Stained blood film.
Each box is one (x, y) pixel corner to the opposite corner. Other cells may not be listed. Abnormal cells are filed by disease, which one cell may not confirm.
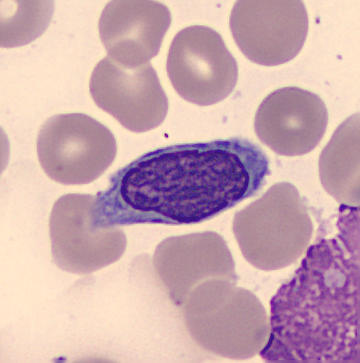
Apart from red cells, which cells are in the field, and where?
Chronic lymphocytic leukemia cell: (92, 137) to (270, 228)